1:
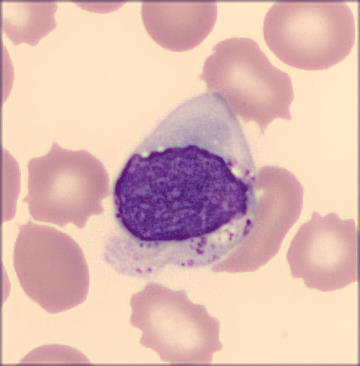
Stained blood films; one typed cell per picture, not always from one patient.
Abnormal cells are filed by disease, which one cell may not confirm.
Large granular lymphocyte.
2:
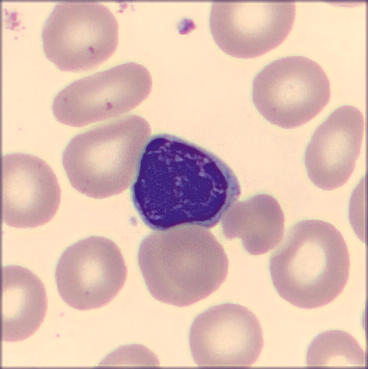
Chronic lymphocytic leukemia cell.
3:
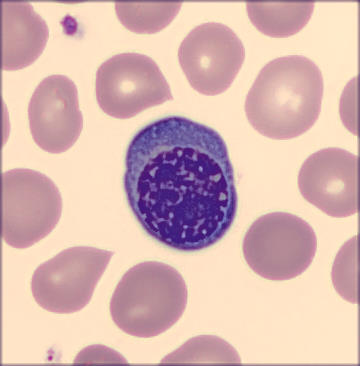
Erythroblast.
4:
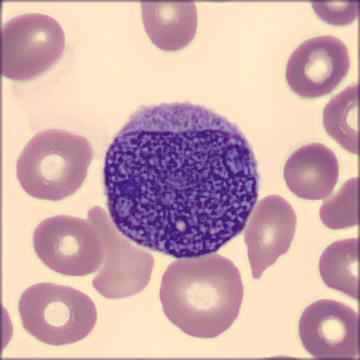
Acute promyelocytic leukemia (AML-M3) cell.
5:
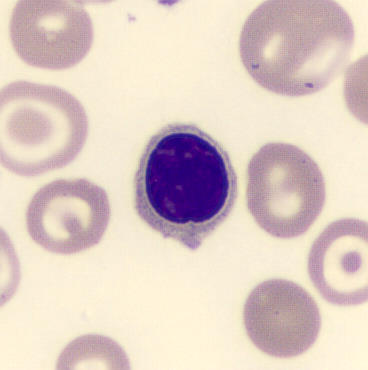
Erythroblast.
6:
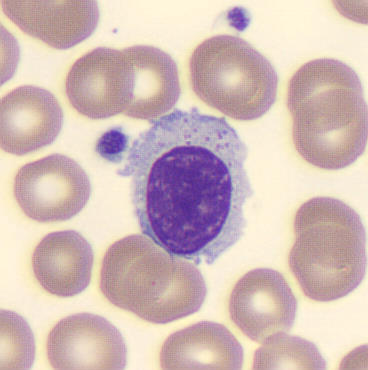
Large granular lymphocyte.